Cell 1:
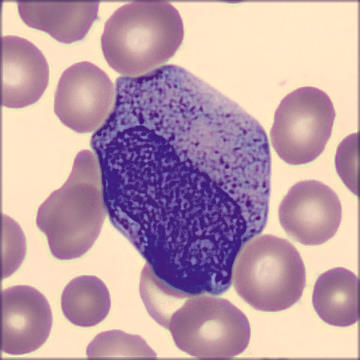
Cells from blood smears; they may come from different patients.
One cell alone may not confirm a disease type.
Acute promyelocytic leukemia (AML-M3) cell.
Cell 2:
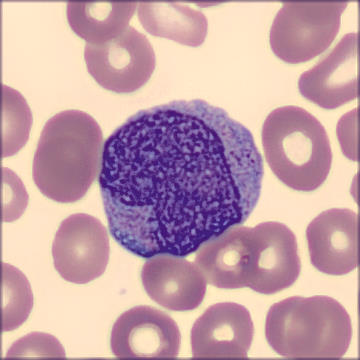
Acute promyelocytic leukemia (AML-M3) cell.